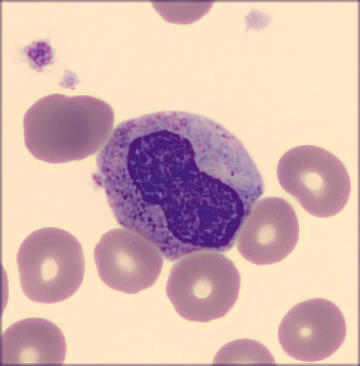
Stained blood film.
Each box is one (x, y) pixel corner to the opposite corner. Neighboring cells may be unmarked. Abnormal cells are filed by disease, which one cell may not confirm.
Metamyelocyte: (96, 108) to (260, 262)